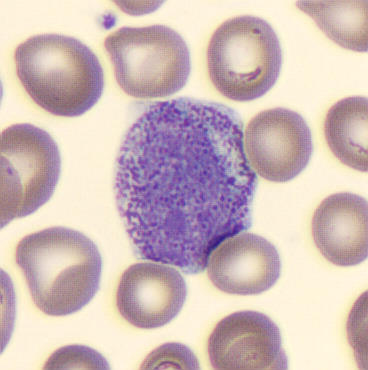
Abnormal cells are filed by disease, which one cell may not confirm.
Microscope photo of a blood film.
Promyelocyte.